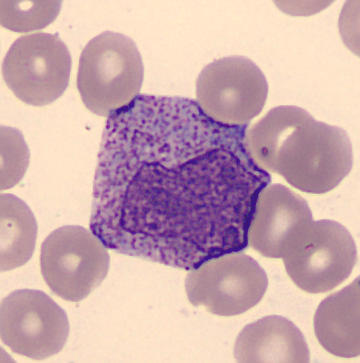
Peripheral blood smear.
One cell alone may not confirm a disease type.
The cell is a promyelocyte.